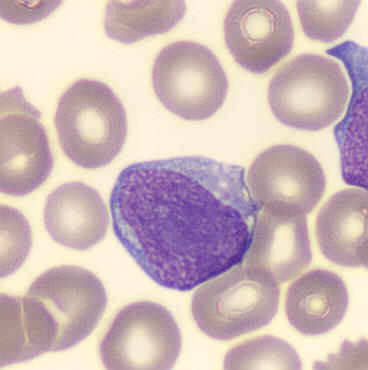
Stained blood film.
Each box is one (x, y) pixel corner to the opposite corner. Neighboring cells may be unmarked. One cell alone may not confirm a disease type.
Undifferentiated blast: (103, 151) to (257, 294)